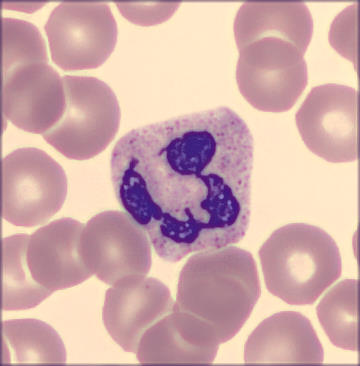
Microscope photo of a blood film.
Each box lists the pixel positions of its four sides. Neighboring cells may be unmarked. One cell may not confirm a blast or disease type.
Neutrophil: left=110, top=106, right=254, bottom=263